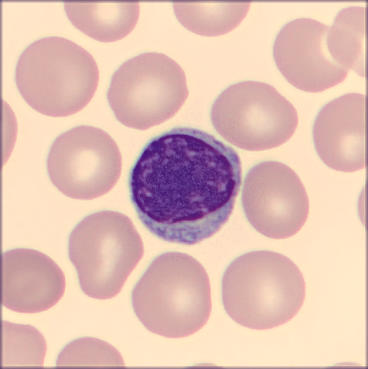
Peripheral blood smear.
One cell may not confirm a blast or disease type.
The cell is a lymphocyte.